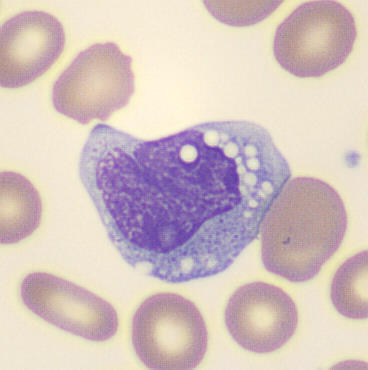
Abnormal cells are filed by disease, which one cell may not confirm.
Stained blood film.
Cell type: monocyte.